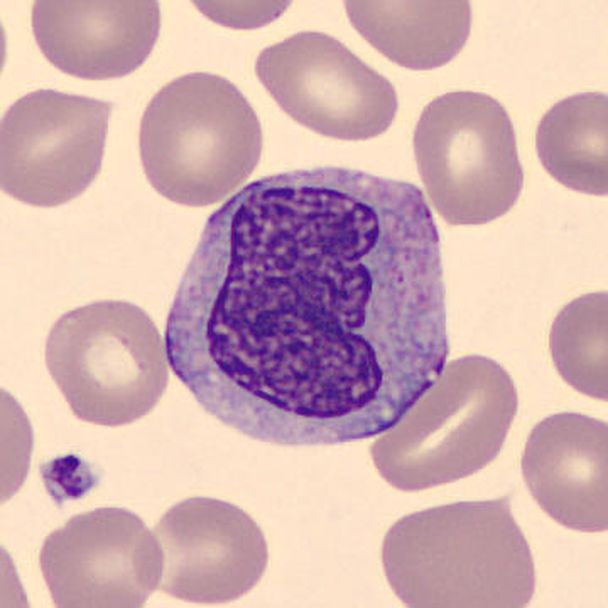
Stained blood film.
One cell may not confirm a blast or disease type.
Classified as a monocyte.